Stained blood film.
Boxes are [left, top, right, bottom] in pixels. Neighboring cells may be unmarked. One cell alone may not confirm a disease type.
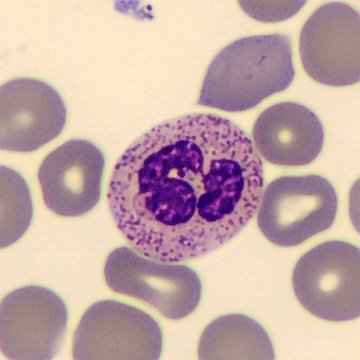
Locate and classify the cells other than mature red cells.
Neutrophil: [104, 111, 266, 264]